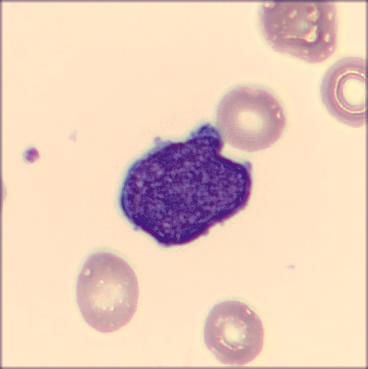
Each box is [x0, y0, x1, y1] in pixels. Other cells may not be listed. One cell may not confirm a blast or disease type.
Peripheral blood smear.
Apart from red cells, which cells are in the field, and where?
Lymphoblast: [116, 122, 254, 248]